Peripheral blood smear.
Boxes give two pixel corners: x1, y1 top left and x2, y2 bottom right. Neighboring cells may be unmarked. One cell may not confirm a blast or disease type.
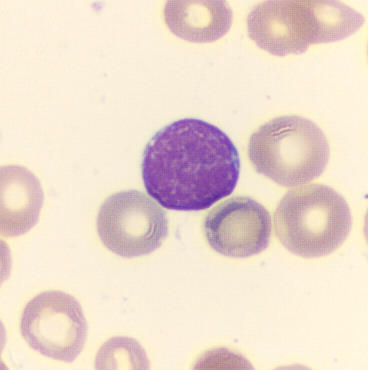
Lymphoblast: x1=139 y1=115 x2=242 y2=212